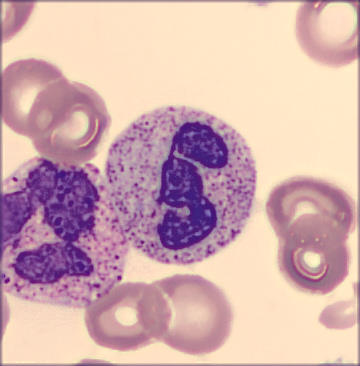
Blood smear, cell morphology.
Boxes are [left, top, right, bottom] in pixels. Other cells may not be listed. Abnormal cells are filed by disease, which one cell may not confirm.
Neutrophil: [103, 103, 257, 266]